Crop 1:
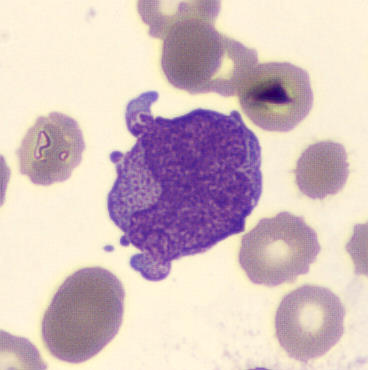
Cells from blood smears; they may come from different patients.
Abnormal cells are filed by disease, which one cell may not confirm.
Acute promyelocytic leukemia (AML-M3) cell.
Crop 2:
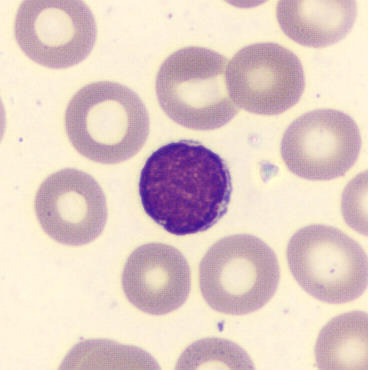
Mantle cell lymphoma cell.